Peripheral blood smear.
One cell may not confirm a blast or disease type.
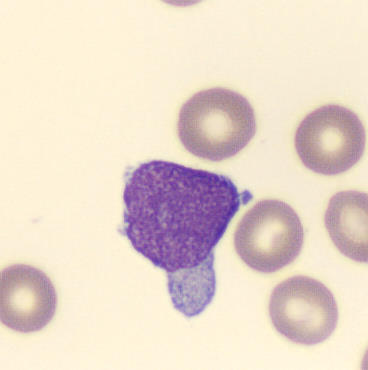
The cell is an undifferentiated blast.